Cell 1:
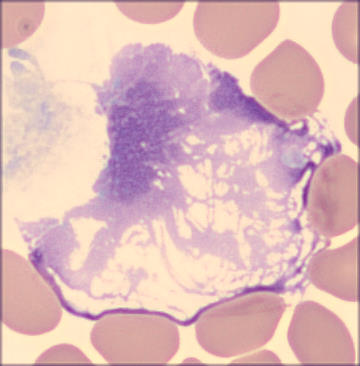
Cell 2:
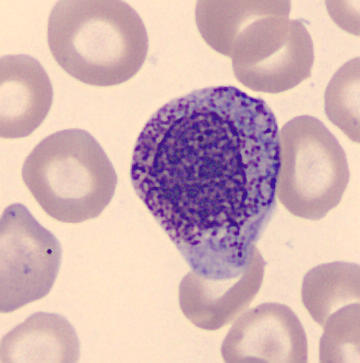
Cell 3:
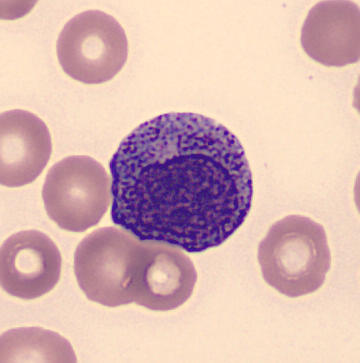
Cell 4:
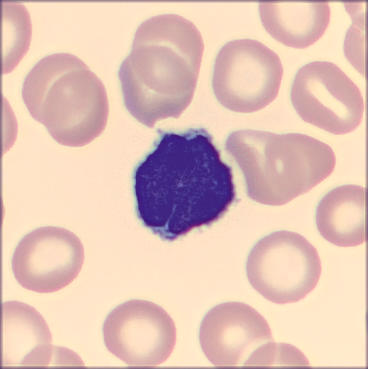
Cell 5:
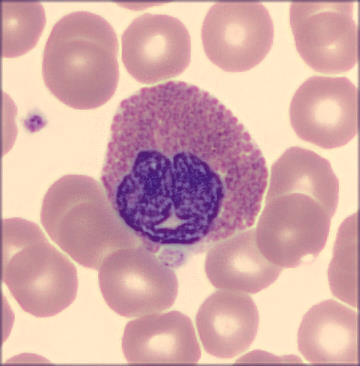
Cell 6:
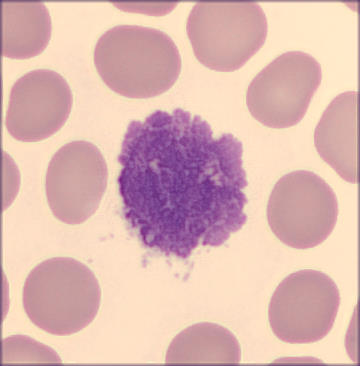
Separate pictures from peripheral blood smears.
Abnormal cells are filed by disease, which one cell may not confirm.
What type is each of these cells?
Cell 1: lysed cell
Cell 2: myelocyte
Cell 3: promyelocyte
Cell 4: Sézary cell
Cell 5: eosinophil
Cell 6: lysed cell